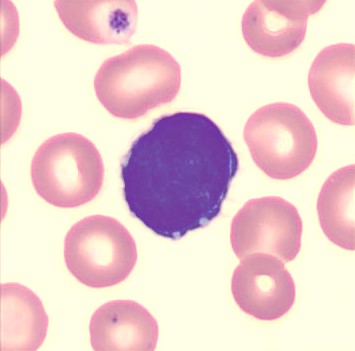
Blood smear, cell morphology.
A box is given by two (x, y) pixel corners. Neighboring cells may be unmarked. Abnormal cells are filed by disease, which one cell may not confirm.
Sézary cell: (117, 109)-(241, 239)